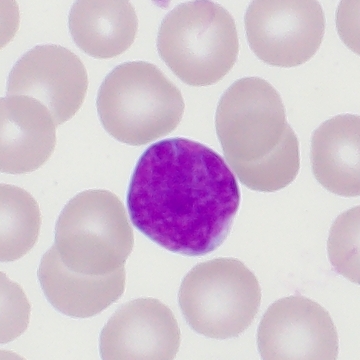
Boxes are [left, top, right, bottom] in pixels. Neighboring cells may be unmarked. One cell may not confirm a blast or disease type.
Microscope photo of a blood film.
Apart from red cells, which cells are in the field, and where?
Follicular lymphoma cell: [123, 135, 242, 257]